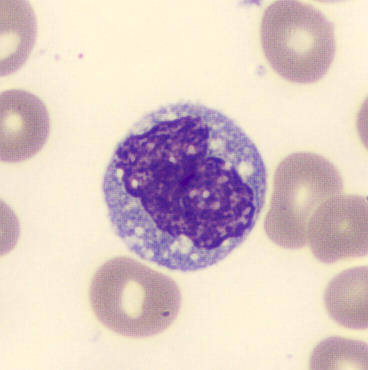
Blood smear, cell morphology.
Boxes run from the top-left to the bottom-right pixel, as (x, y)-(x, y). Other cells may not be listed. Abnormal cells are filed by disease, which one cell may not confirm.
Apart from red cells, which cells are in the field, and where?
Monocyte: (99, 99)-(270, 275)